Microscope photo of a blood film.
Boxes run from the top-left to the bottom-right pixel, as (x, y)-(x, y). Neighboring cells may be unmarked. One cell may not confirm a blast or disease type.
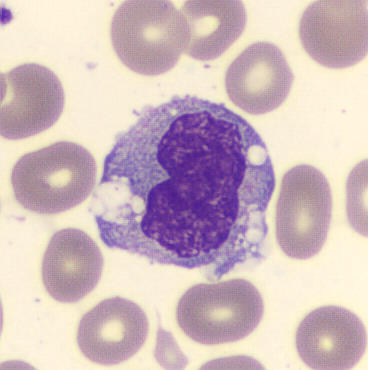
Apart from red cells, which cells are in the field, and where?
Monocyte: (89, 90)-(276, 278)